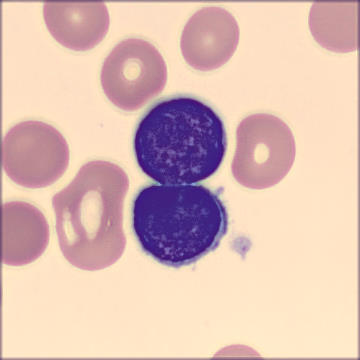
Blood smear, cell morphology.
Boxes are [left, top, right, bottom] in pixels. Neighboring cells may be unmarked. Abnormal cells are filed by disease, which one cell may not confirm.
Lymphoblast: [130, 182, 228, 269]
Lymphoblast: [132, 93, 227, 184]